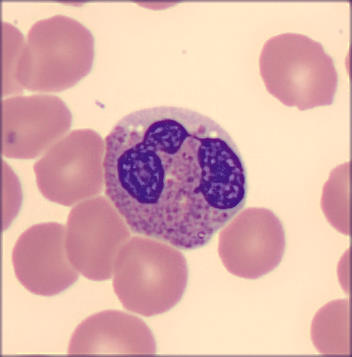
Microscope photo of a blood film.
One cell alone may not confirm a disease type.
Eosinophil.